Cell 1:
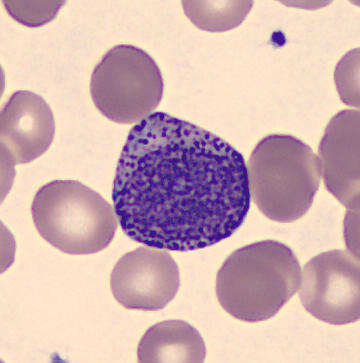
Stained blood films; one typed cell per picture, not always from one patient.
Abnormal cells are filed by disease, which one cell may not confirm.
Myelocyte.
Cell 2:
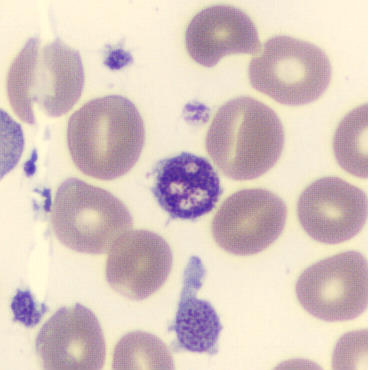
Giant platelet.